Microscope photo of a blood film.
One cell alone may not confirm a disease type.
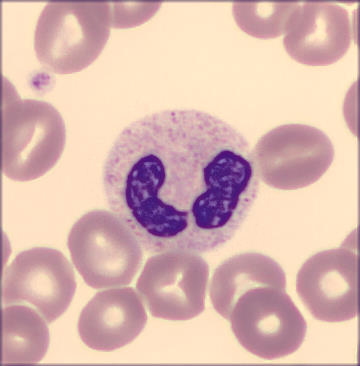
Cell type: neutrophil.